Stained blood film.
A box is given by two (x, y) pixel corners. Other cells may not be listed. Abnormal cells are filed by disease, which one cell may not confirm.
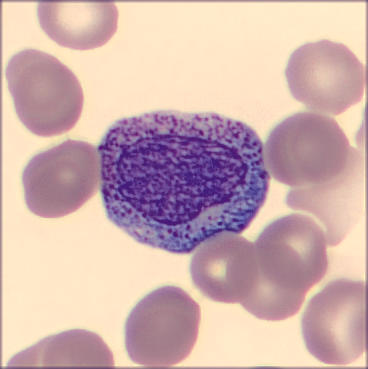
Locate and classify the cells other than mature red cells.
Promyelocyte: (94, 103)-(269, 255)